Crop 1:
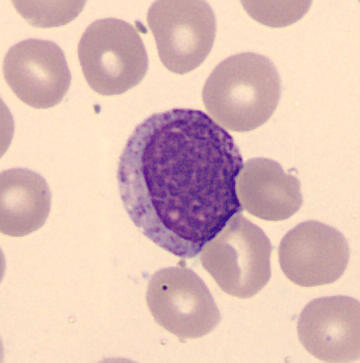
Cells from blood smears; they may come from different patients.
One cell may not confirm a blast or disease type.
Myelocyte.
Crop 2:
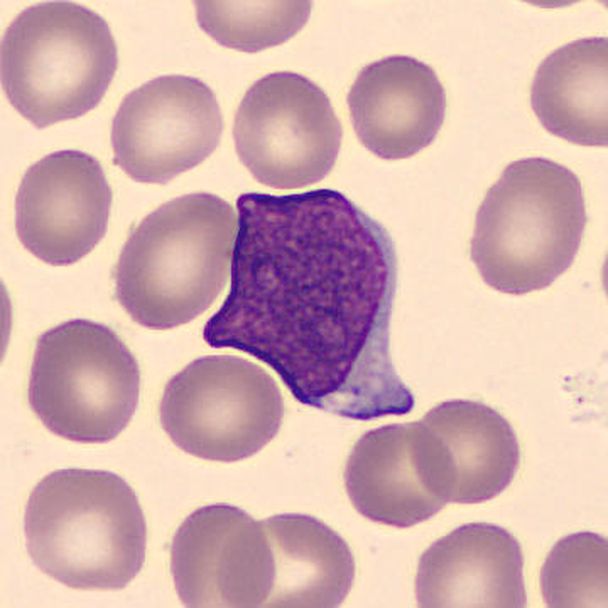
Myeloblast.